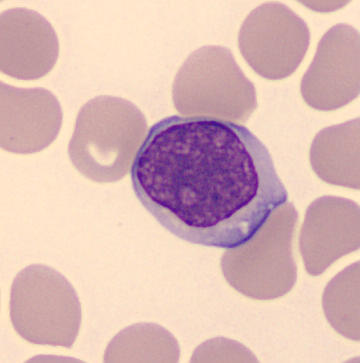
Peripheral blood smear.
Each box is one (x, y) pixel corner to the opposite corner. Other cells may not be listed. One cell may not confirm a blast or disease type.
Hyperbasophilic/activated lymphocyte: (128, 114) to (286, 250)